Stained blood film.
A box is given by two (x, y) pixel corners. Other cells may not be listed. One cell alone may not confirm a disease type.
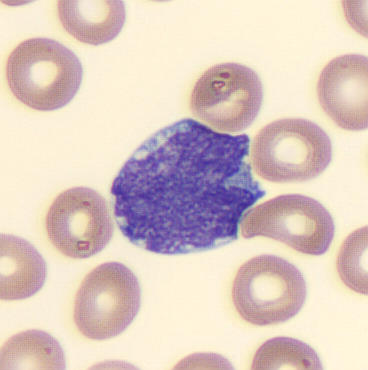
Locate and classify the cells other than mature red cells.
Undifferentiated blast: (107, 116)-(265, 259)